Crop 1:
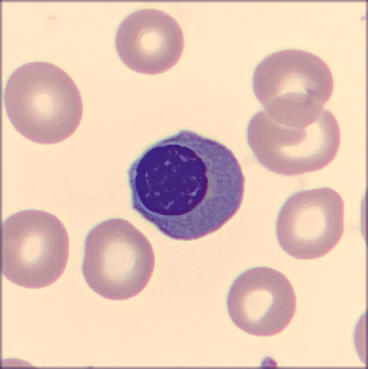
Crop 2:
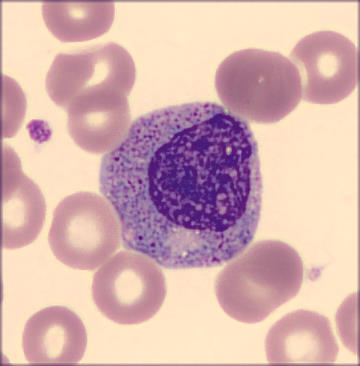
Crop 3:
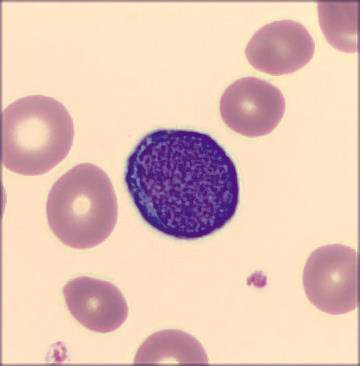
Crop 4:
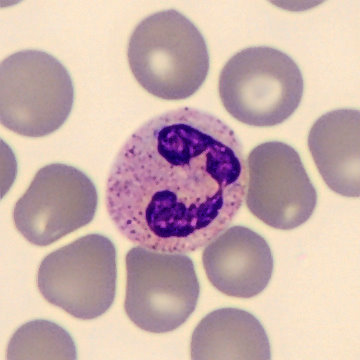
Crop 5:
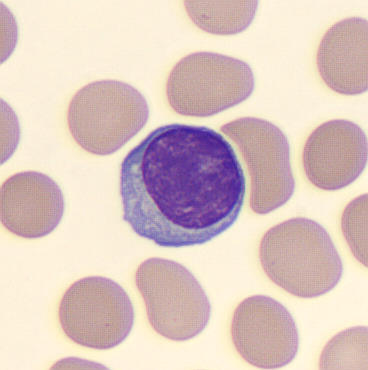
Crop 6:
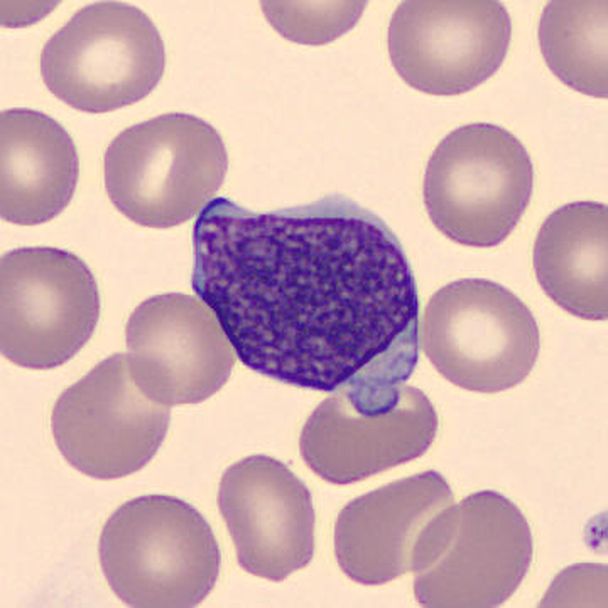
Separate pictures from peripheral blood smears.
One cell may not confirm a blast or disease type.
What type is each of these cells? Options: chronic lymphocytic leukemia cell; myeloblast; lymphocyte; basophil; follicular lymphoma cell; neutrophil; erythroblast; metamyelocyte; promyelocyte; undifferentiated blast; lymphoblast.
Crop 1: erythroblast
Crop 2: promyelocyte
Crop 3: lymphoblast
Crop 4: neutrophil
Crop 5: chronic lymphocytic leukemia cell
Crop 6: myeloblast